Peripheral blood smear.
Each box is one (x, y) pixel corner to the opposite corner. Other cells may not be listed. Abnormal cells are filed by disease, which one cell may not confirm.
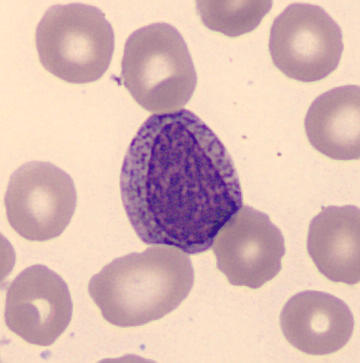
(118, 105) to (244, 255): myelocyte